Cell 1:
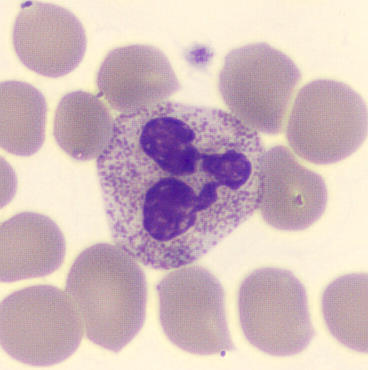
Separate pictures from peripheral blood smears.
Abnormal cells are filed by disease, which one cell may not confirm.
Neutrophil.
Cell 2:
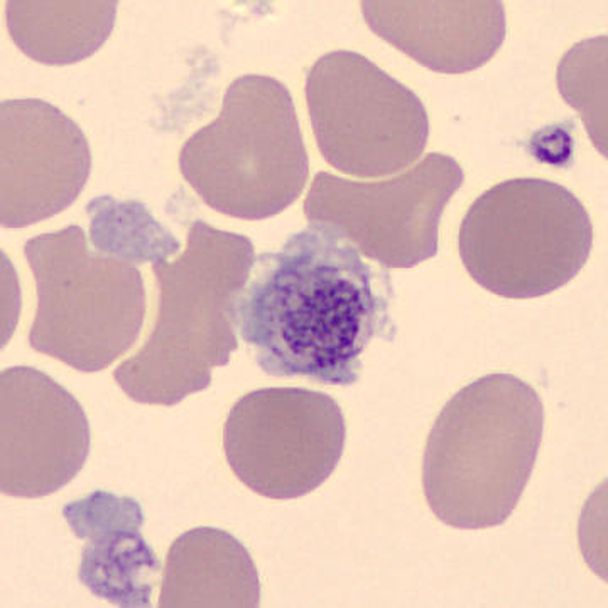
Giant platelet.
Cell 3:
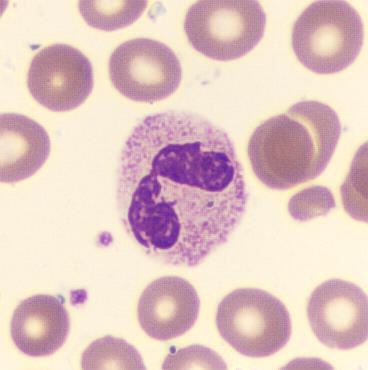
Neutrophil.
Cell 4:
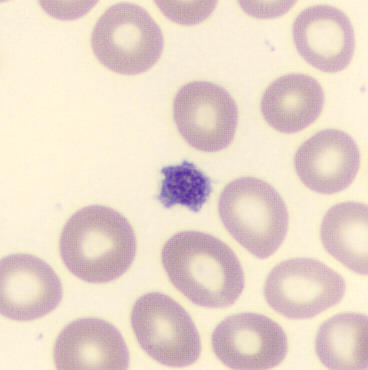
Giant platelet.